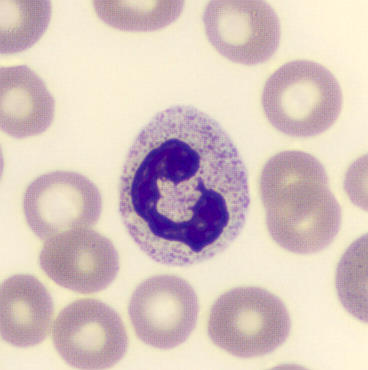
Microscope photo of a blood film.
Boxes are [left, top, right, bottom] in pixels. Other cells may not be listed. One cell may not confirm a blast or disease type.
[114, 104, 252, 268]: neutrophil